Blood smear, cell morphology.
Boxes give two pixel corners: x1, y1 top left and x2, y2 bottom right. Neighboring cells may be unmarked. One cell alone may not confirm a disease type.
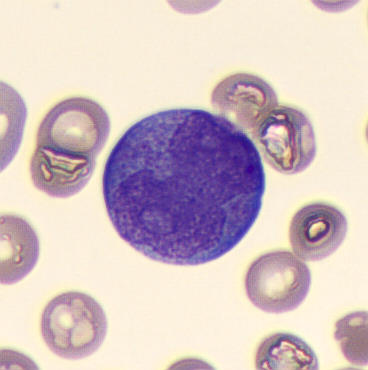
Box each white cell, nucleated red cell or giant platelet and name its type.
Acute promyelocytic leukemia (AML-M3) cell: x1=98 y1=104 x2=269 y2=272